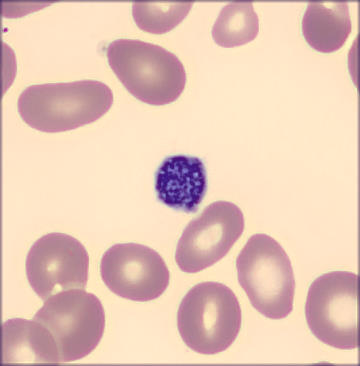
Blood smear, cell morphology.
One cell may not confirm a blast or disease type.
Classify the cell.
Giant platelet.